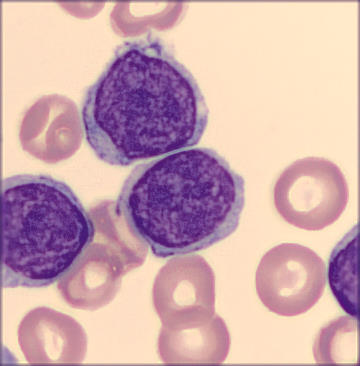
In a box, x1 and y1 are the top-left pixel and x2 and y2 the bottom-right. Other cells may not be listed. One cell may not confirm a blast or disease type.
Blood smear, cell morphology.
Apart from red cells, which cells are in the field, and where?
Chronic lymphocytic leukemia cell: x1=0 y1=170 x2=92 y2=287
Chronic lymphocytic leukemia cell: x1=81 y1=38 x2=208 y2=169
Chronic lymphocytic leukemia cell: x1=118 y1=147 x2=246 y2=257
3 cells are marked: chronic lymphocytic leukemia cell (3).